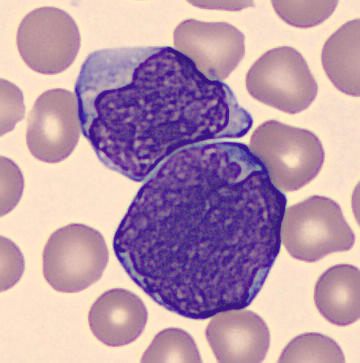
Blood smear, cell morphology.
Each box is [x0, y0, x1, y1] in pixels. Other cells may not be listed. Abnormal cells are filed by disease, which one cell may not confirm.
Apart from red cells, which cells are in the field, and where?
Lymphoblast: [48, 15, 235, 140]
Lymphoblast: [110, 127, 285, 324]